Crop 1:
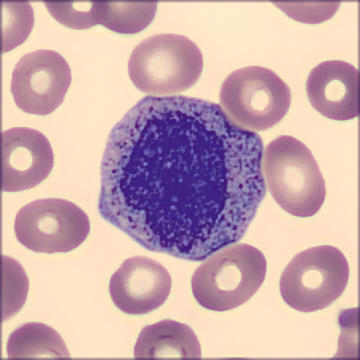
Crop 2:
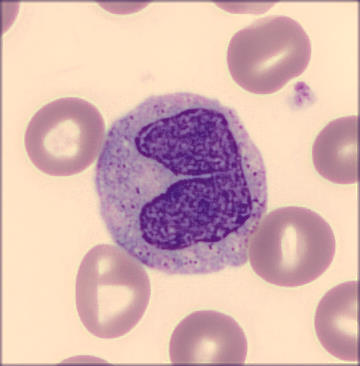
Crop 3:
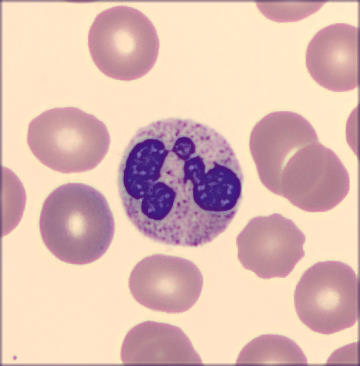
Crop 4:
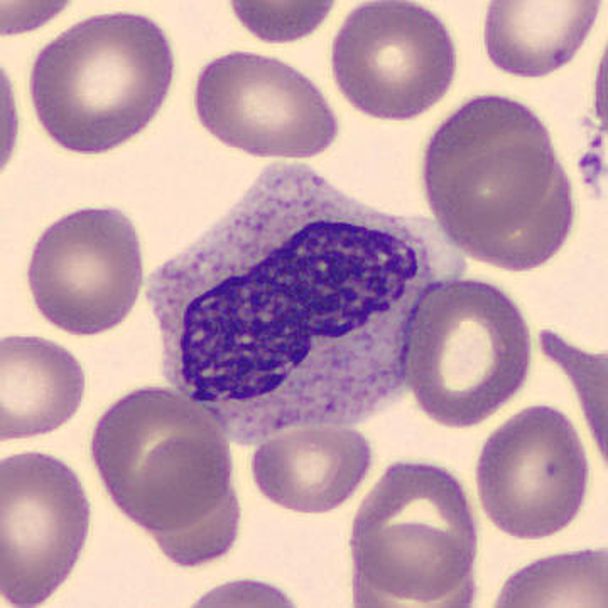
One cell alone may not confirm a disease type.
Stained blood films; one typed cell per picture, not always from one patient.
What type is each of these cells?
Crop 1: acute promyelocytic leukemia (AML-M3) cell
Crop 2: monocyte
Crop 3: neutrophil
Crop 4: metamyelocyte